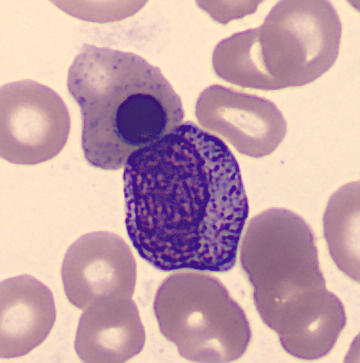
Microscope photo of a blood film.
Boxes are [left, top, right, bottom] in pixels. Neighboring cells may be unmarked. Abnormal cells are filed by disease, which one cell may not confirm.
Erythroblast: [41, 17, 185, 164]
Promyelocyte: [121, 123, 250, 274]